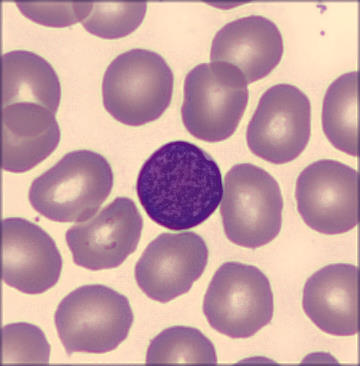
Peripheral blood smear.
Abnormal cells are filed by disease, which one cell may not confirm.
This is a follicular lymphoma cell.